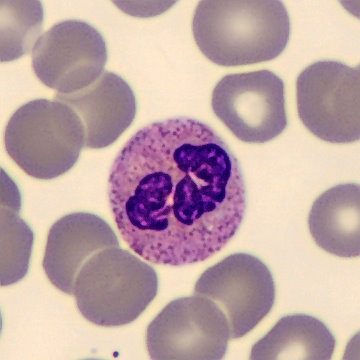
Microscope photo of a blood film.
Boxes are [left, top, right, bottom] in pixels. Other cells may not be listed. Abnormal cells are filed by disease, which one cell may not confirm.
Neutrophil: [103, 115, 249, 268]